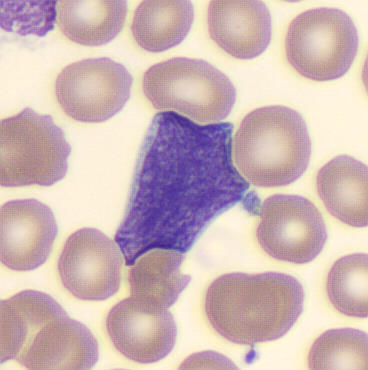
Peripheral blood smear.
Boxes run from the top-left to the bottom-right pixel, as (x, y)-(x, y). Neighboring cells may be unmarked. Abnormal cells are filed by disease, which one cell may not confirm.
Mantle cell lymphoma cell: (112, 103)-(249, 278)